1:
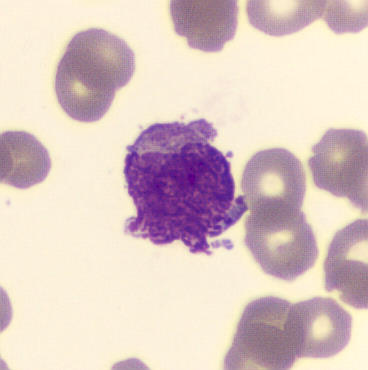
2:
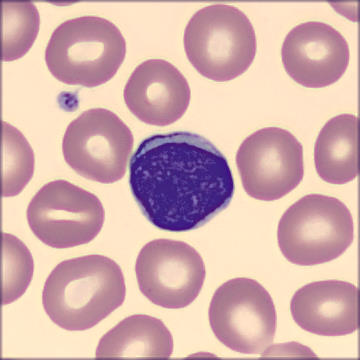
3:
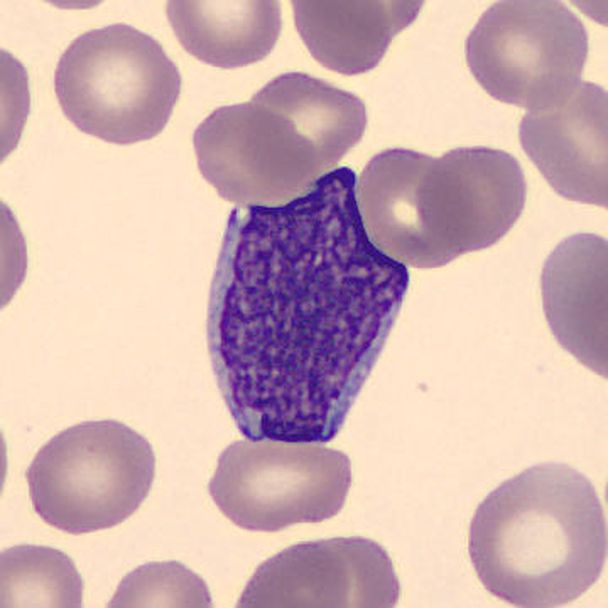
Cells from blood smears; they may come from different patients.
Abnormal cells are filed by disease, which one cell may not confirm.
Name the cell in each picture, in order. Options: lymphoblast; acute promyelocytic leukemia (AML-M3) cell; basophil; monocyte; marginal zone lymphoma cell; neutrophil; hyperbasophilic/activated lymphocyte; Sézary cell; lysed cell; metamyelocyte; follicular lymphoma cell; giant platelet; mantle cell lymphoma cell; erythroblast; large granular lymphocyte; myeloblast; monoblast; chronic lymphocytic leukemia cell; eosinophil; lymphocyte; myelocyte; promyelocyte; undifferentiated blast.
1: acute promyelocytic leukemia (AML-M3) cell
2: chronic lymphocytic leukemia cell
3: myeloblast